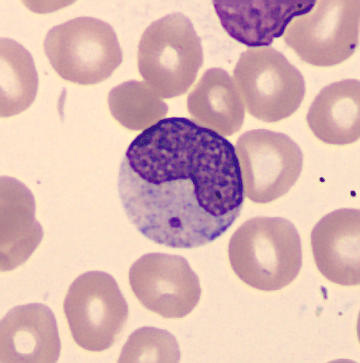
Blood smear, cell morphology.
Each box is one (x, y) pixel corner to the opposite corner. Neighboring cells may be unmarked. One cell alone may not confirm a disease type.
(115, 115) to (247, 252): metamyelocyte